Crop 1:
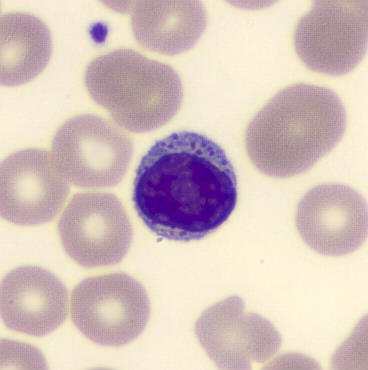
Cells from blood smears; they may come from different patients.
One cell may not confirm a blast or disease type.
Large granular lymphocyte.
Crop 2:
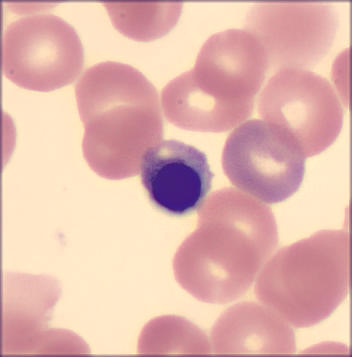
Erythroblast.